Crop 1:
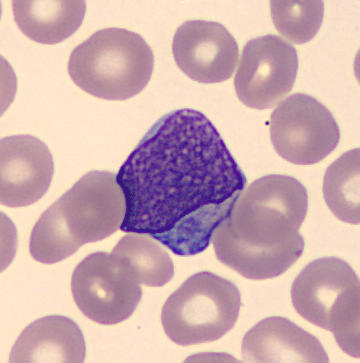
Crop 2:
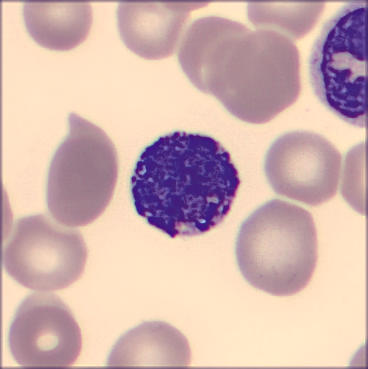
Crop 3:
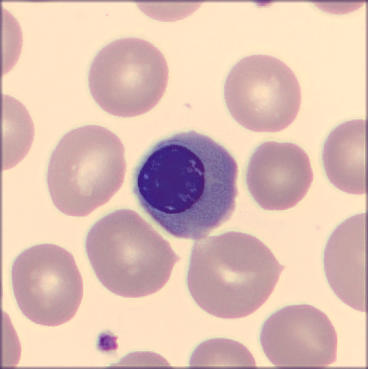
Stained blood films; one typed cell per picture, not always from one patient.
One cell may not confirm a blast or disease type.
Crop 1: myeloblast
Crop 2: basophil
Crop 3: erythroblast